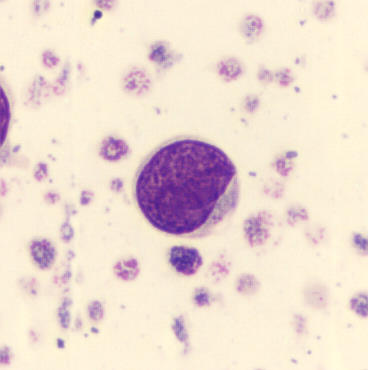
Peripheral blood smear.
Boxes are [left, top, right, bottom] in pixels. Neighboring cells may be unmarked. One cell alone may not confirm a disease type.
Sézary cell: [133, 135, 241, 239]